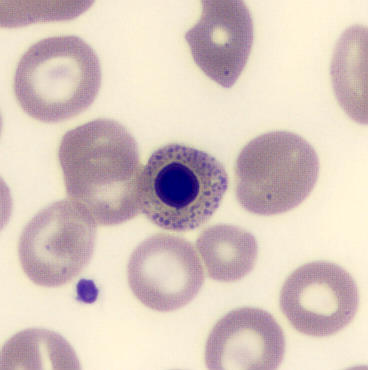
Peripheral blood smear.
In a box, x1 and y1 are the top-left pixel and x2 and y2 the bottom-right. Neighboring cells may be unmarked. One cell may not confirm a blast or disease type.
Erythroblast: x1=135 y1=142 x2=227 y2=231